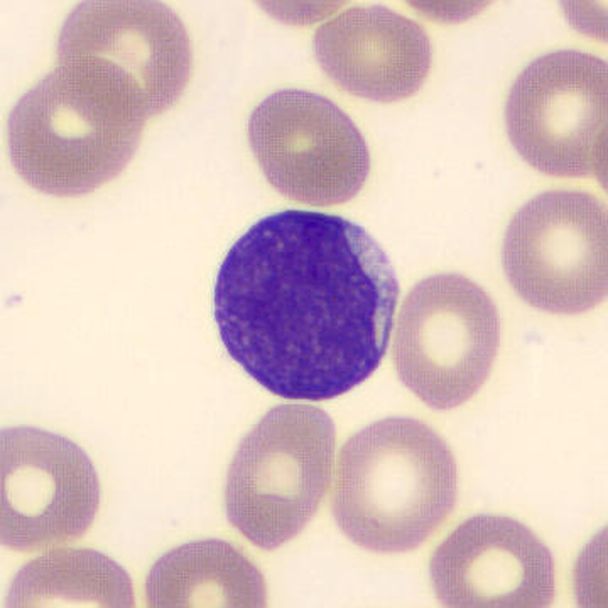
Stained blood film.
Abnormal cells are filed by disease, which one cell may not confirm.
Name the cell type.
Myeloblast.